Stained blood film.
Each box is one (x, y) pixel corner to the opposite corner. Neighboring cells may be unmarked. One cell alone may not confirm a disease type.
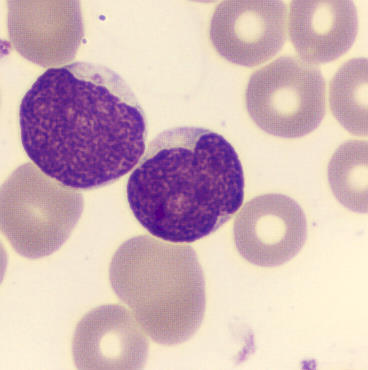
(18, 59) to (147, 192): myeloblast
(126, 125) to (246, 243): myeloblast